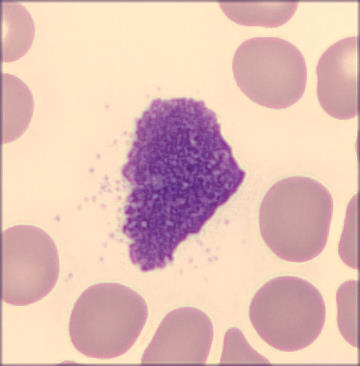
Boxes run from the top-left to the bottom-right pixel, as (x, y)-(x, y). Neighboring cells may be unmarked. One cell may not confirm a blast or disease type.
Microscope photo of a blood film.
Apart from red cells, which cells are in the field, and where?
Lysed cell: (118, 97)-(246, 272)